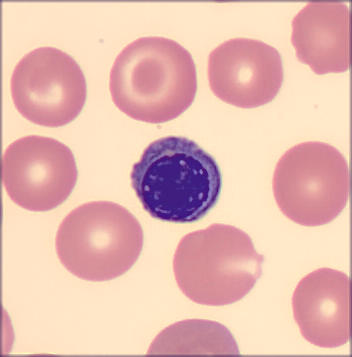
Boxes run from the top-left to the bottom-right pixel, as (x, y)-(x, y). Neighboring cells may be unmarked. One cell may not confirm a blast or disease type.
Peripheral blood smear.
Erythroblast: (130, 134)-(225, 224)